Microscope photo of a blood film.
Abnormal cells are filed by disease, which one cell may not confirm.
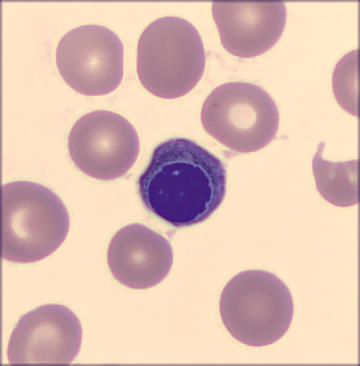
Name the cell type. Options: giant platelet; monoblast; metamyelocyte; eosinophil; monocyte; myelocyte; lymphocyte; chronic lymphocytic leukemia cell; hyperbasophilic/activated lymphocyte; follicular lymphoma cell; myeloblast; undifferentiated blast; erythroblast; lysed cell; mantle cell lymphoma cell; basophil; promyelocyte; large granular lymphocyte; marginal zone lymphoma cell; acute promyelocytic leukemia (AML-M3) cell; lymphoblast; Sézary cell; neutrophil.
Erythroblast.